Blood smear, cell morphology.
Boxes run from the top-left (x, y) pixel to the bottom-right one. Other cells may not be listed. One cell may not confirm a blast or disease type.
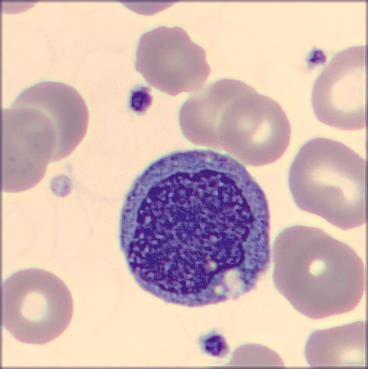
(116, 146) to (272, 309): monocyte